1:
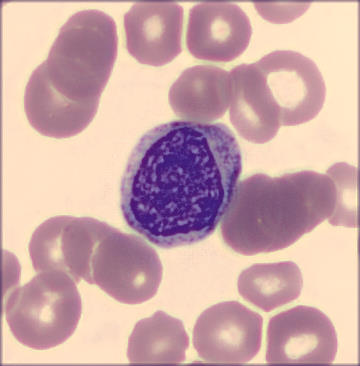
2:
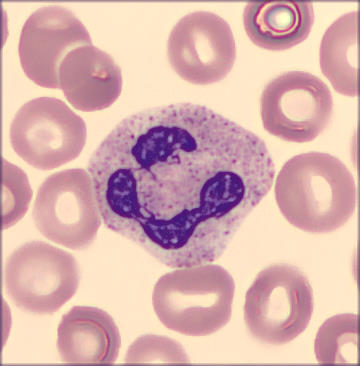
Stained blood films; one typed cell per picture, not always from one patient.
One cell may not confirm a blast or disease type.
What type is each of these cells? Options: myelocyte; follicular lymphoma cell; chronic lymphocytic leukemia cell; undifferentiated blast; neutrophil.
1: myelocyte
2: neutrophil